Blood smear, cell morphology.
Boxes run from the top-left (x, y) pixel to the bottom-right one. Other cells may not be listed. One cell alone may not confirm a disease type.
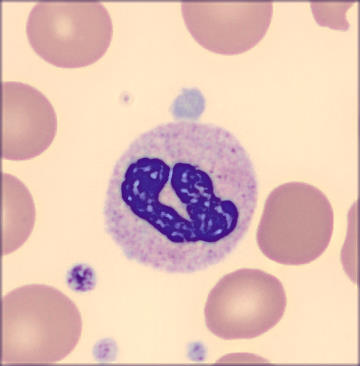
Neutrophil: (101, 119) to (257, 275)